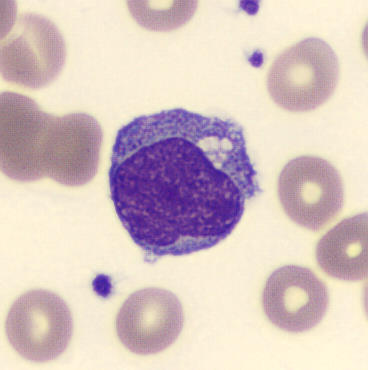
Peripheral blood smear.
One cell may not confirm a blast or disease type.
Classified as a monocyte.